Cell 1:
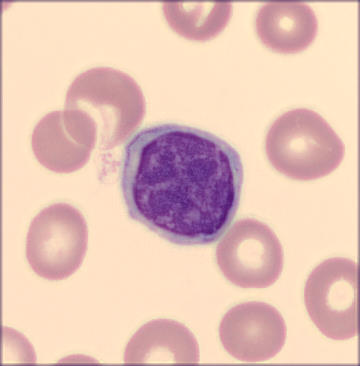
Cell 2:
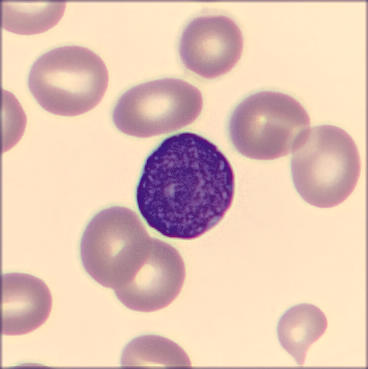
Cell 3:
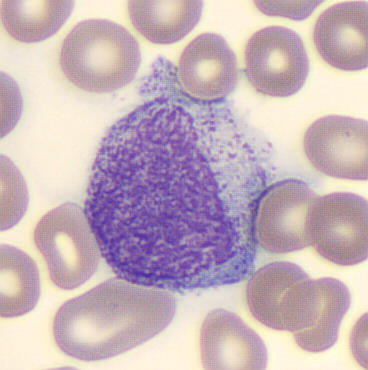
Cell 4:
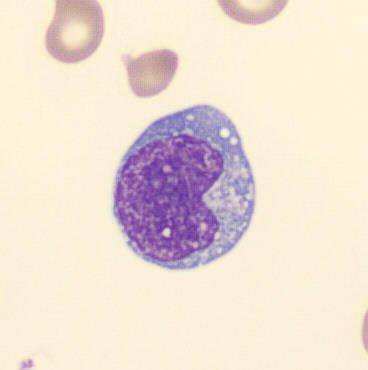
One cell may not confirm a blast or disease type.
Stained blood films; one typed cell per picture, not always from one patient.
Cell 1: chronic lymphocytic leukemia cell
Cell 2: lymphoblast
Cell 3: promyelocyte
Cell 4: hyperbasophilic/activated lymphocyte